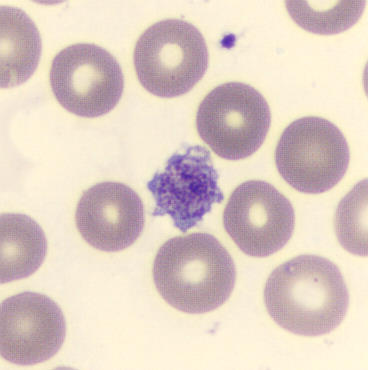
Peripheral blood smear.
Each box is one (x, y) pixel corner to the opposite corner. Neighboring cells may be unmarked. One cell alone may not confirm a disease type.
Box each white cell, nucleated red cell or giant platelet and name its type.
Giant platelet: (146, 142) to (223, 234)